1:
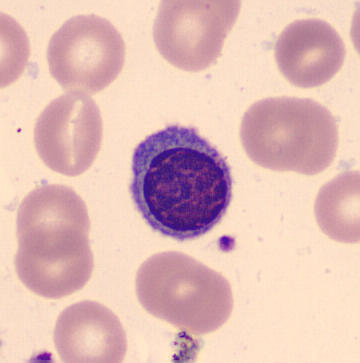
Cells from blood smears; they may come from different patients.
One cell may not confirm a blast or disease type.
Marginal zone lymphoma cell.
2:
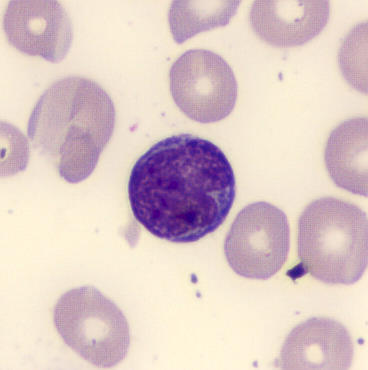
Lymphoblast.
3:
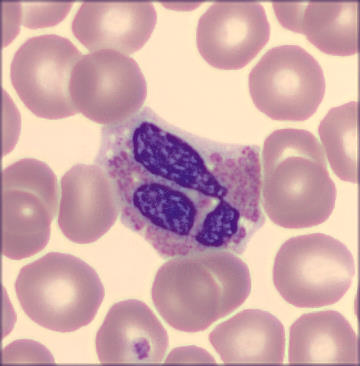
Eosinophil.
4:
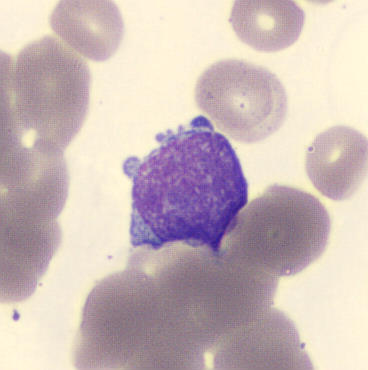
Undifferentiated blast.
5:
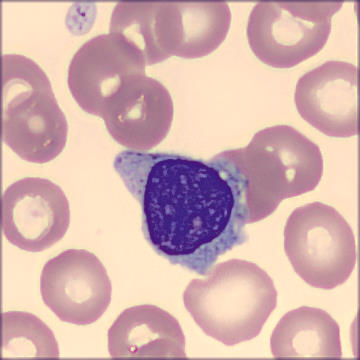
Large granular lymphocyte.
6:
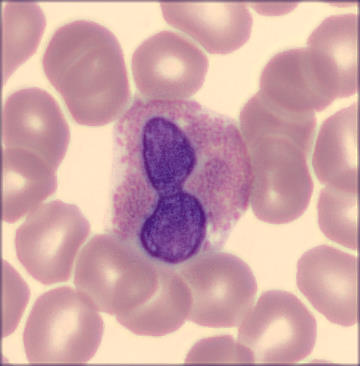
Eosinophil.